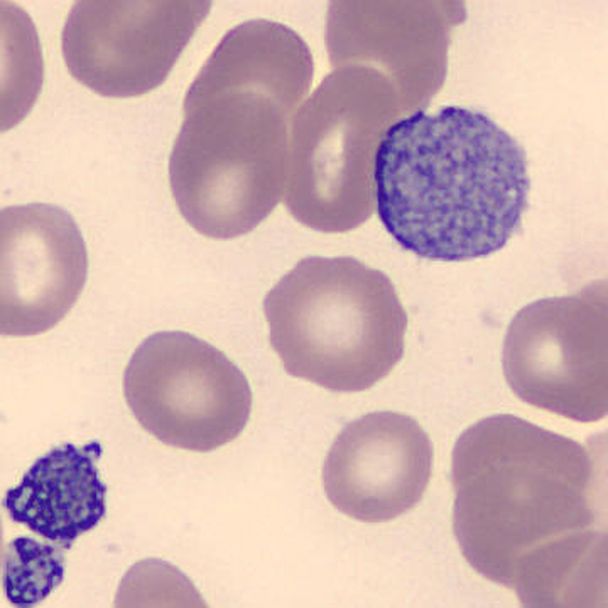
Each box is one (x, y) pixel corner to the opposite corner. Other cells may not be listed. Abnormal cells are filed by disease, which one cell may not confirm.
Blood smear, cell morphology.
(371, 101) to (530, 264): giant platelet